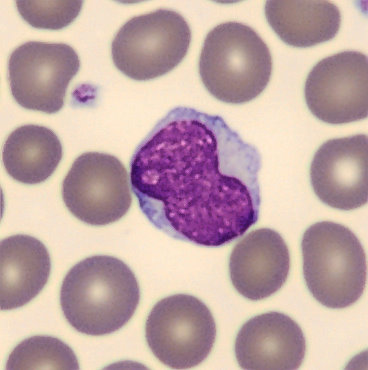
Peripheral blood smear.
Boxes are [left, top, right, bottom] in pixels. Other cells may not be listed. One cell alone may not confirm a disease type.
[127, 103, 263, 250]: follicular lymphoma cell